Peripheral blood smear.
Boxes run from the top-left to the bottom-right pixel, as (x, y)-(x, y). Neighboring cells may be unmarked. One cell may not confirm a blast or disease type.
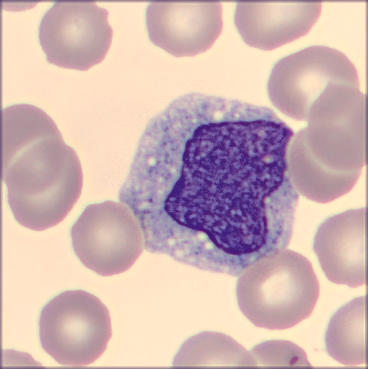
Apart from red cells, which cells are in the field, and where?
Monocyte: (118, 87)-(300, 278)